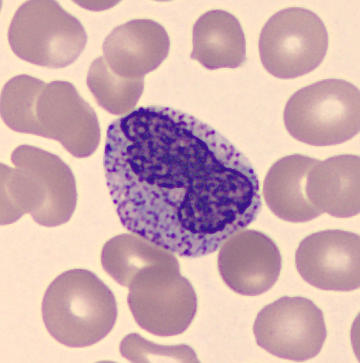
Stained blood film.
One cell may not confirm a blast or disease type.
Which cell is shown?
Metamyelocyte.